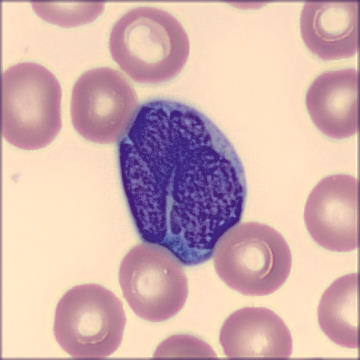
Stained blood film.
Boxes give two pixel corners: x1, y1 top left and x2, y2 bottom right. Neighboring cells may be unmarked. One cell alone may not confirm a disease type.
Undifferentiated blast: x1=113 y1=97 x2=251 y2=266